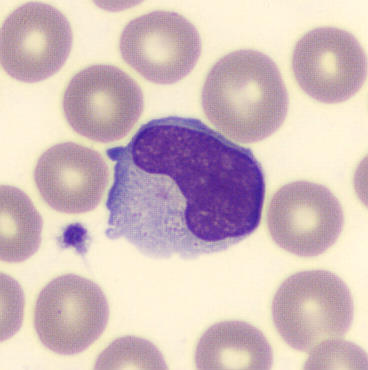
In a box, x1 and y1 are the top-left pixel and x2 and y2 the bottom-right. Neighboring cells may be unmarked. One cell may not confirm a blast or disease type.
Blood smear, cell morphology.
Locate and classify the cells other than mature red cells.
Hyperbasophilic/activated lymphocyte: x1=103 y1=114 x2=267 y2=261